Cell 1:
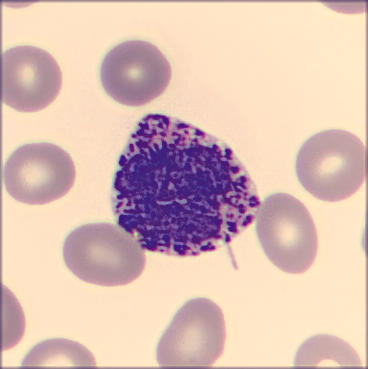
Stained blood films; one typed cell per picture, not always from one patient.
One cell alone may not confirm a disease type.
Basophil.
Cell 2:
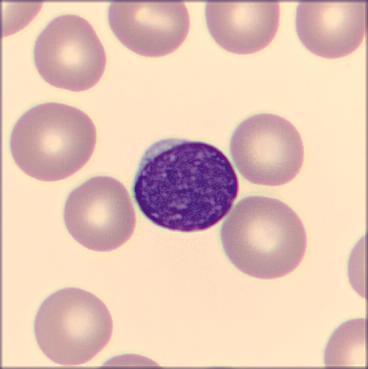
Lymphocyte.